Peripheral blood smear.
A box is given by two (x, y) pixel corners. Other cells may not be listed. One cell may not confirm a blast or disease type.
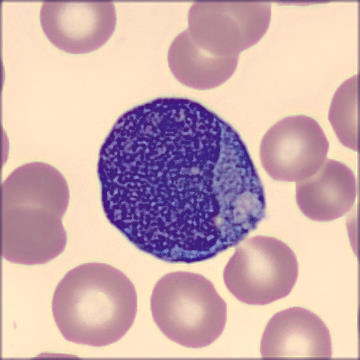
(94, 95)-(267, 265): myeloblast